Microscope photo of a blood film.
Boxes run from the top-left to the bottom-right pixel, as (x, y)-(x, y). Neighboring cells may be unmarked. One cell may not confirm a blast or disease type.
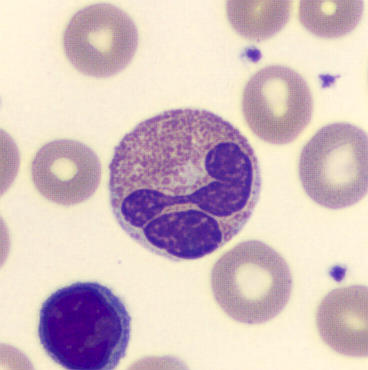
(40, 258)-(149, 369): lymphocyte
(106, 104)-(264, 261): eosinophil